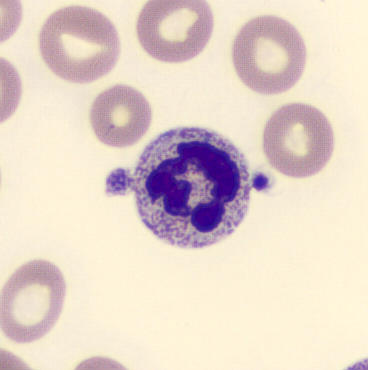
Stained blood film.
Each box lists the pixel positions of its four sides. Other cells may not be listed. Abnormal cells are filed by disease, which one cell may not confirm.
Neutrophil: left=131, top=122, right=254, bottom=252